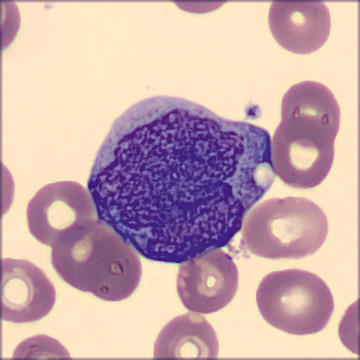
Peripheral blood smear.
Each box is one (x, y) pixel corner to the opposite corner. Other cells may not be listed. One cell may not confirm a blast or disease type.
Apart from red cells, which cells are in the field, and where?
Acute promyelocytic leukemia (AML-M3) cell: (85, 93) to (276, 265)